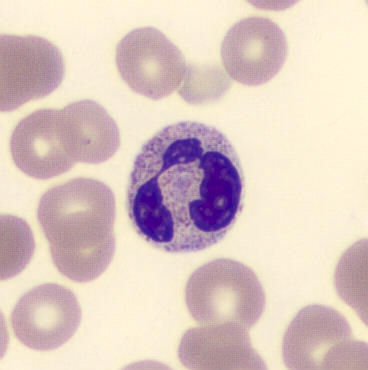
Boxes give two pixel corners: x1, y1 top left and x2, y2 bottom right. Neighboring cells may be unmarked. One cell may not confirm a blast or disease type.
Microscope photo of a blood film.
x1=124 y1=118 x2=247 y2=256: neutrophil